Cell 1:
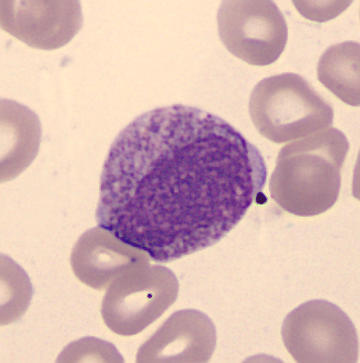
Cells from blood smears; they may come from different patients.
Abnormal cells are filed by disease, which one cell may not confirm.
Myelocyte.
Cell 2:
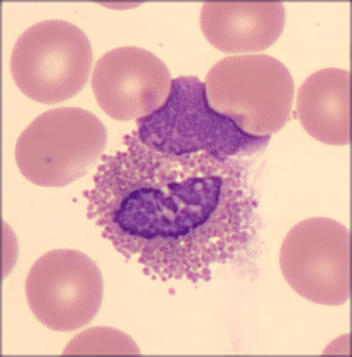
Eosinophil.